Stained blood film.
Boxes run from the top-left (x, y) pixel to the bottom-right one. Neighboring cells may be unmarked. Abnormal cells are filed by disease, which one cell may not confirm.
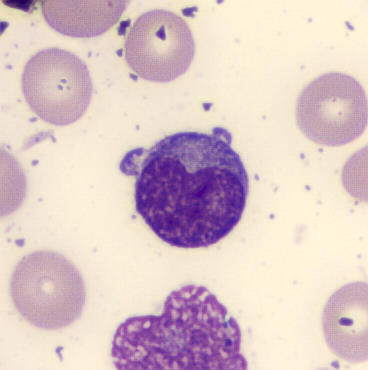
Lysed cell: (93, 267) to (284, 370)
Lymphoblast: (132, 125) to (251, 252)